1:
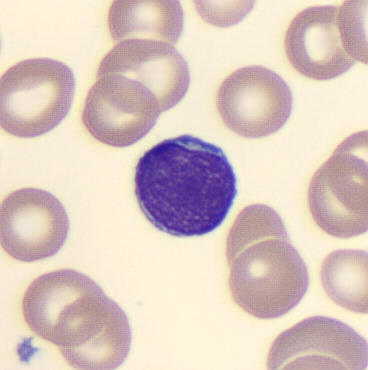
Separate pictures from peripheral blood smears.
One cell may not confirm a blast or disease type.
Lymphoblast.
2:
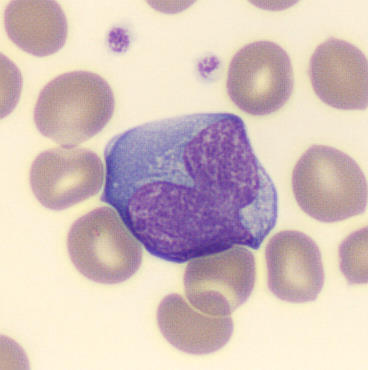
Hyperbasophilic/activated lymphocyte.